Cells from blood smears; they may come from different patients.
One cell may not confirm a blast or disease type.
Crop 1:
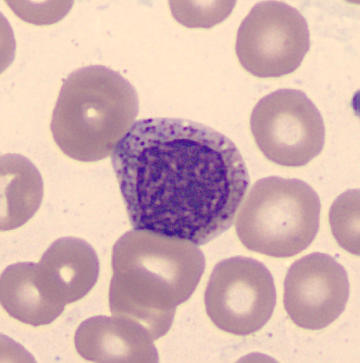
Myelocyte.
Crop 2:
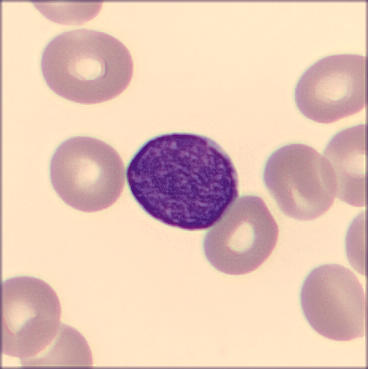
Lymphoblast.